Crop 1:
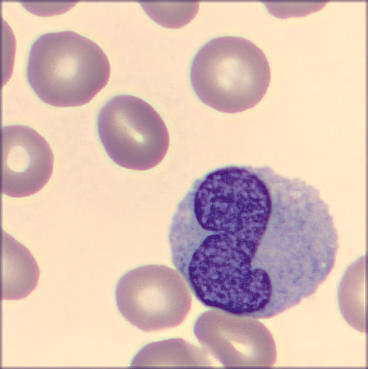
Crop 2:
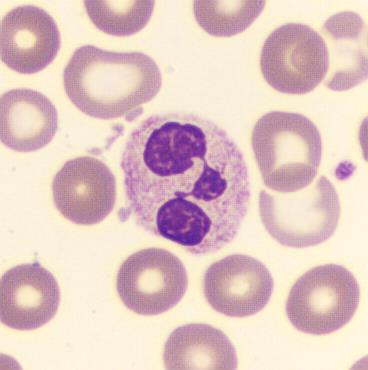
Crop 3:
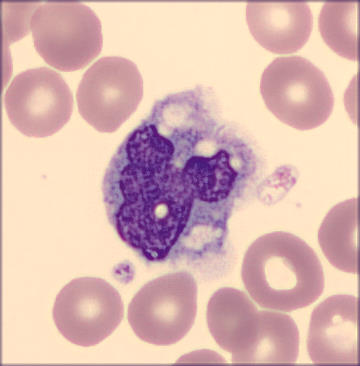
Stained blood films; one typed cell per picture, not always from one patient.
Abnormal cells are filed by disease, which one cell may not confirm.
Crop 1: monocyte
Crop 2: neutrophil
Crop 3: monocyte